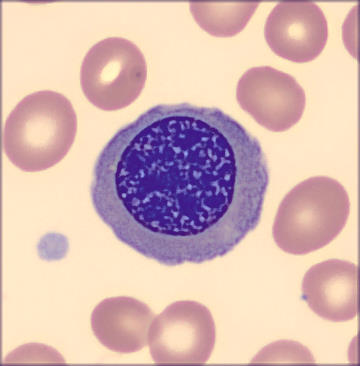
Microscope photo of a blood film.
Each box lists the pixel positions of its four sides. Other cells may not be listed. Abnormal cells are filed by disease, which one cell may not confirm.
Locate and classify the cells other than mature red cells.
Erythroblast: left=89, top=100, right=266, bottom=268